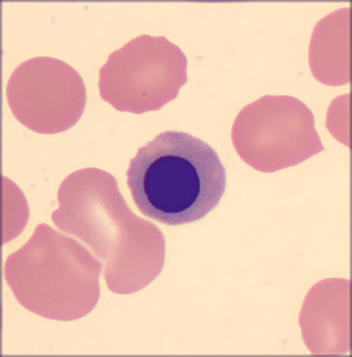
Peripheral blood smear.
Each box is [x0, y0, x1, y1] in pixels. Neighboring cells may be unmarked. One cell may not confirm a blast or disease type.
Erythroblast: [126, 130, 226, 226]